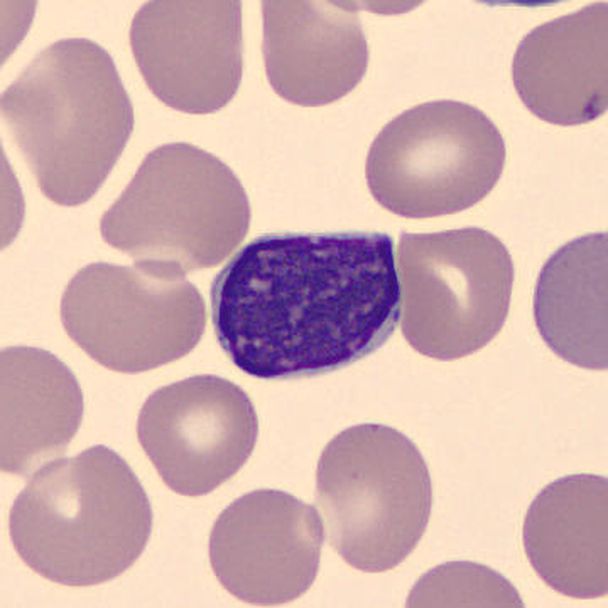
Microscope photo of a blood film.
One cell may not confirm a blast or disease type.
Cell type: chronic lymphocytic leukemia cell.